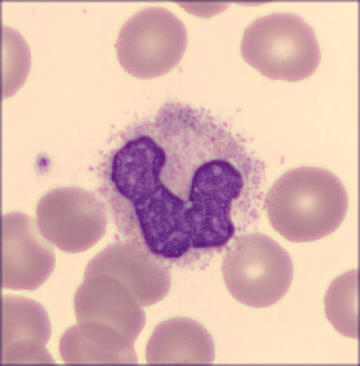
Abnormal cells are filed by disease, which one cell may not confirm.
Peripheral blood smear.
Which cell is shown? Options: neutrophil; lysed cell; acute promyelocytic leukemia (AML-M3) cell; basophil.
Lysed cell.